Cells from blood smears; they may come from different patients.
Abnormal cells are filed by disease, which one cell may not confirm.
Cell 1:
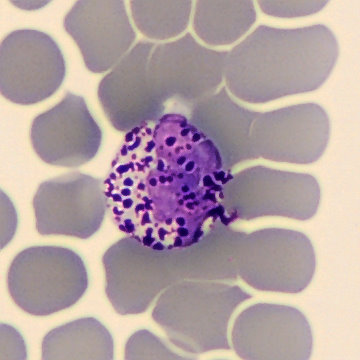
Basophil.
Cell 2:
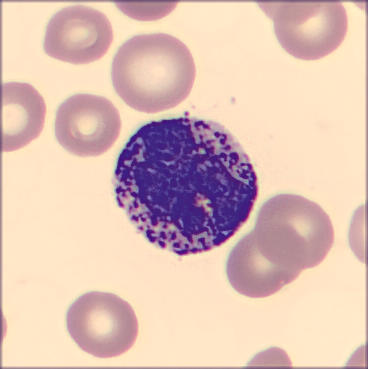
Basophil.
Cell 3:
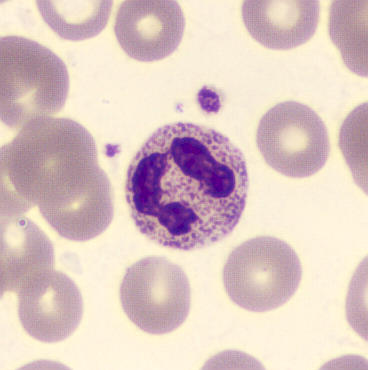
Neutrophil.
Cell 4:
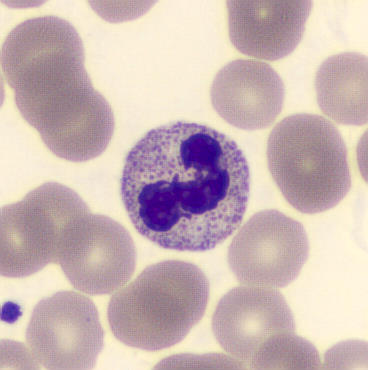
Neutrophil.